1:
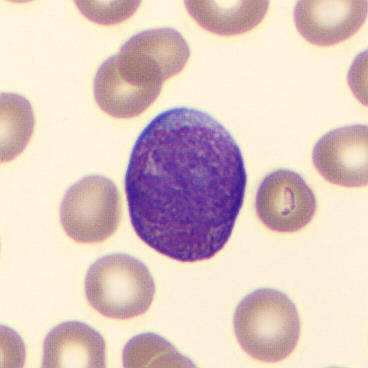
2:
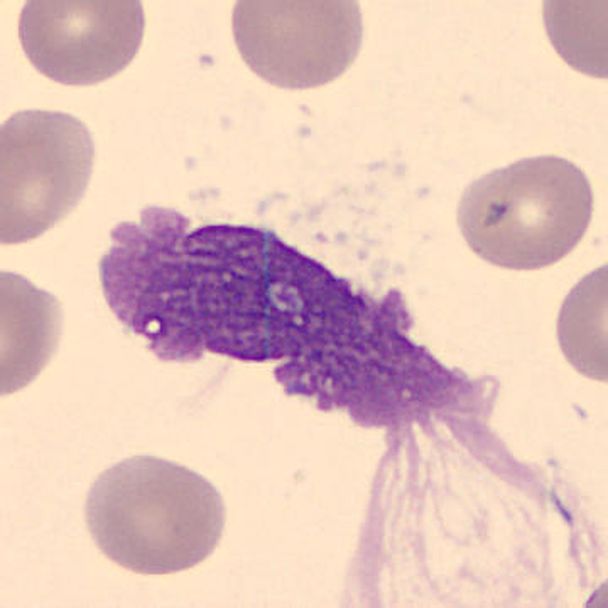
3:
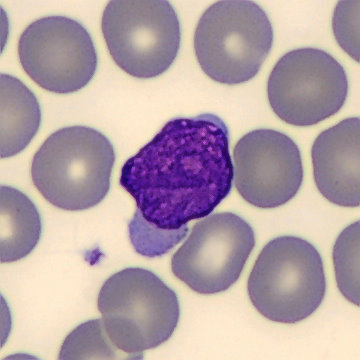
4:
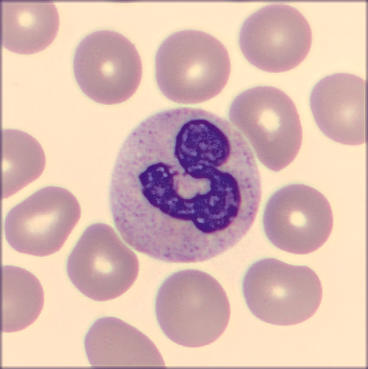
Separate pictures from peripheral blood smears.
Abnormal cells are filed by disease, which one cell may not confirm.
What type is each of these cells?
1: acute promyelocytic leukemia (AML-M3) cell
2: lysed cell
3: follicular lymphoma cell
4: neutrophil